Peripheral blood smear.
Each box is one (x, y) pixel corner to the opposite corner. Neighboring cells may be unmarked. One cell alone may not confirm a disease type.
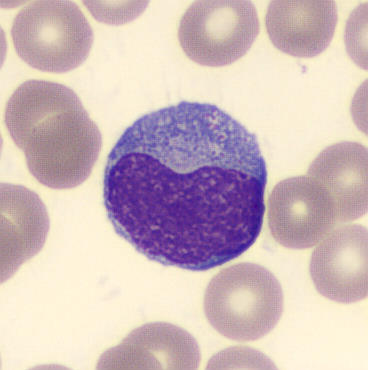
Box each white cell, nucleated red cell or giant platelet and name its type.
Hyperbasophilic/activated lymphocyte: (100, 99) to (271, 274)